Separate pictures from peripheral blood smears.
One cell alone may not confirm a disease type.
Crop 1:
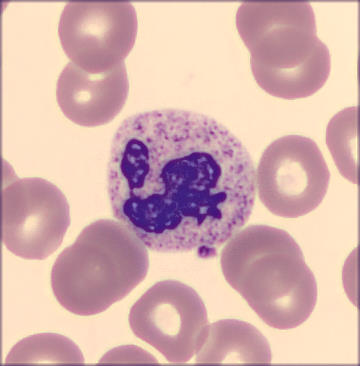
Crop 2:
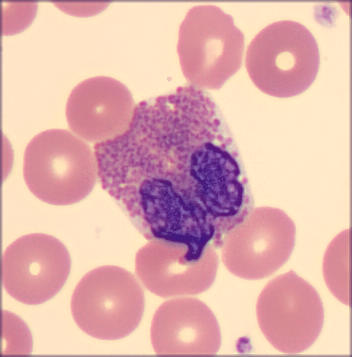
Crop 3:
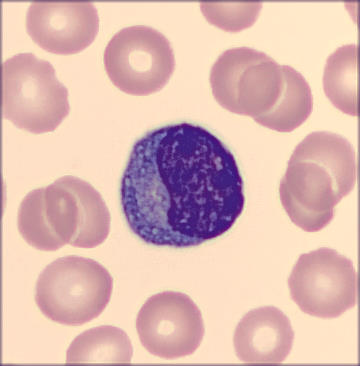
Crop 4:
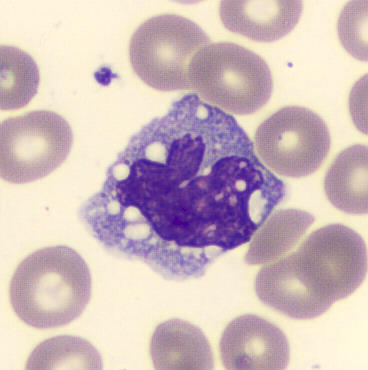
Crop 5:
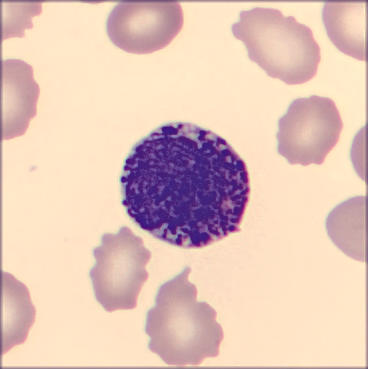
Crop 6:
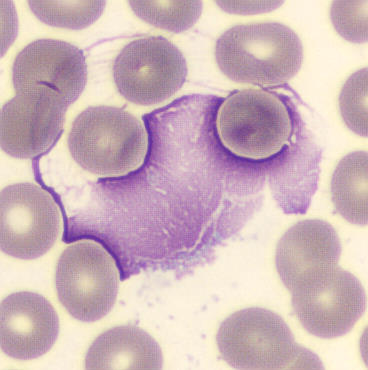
Crop 1: neutrophil
Crop 2: eosinophil
Crop 3: hyperbasophilic/activated lymphocyte
Crop 4: monocyte
Crop 5: basophil
Crop 6: lysed cell